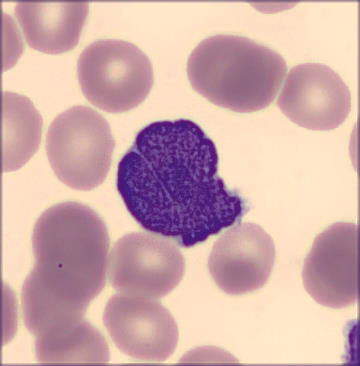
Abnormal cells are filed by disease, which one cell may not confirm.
Blood smear, cell morphology.
Acute promyelocytic leukemia (AML-M3) cell.